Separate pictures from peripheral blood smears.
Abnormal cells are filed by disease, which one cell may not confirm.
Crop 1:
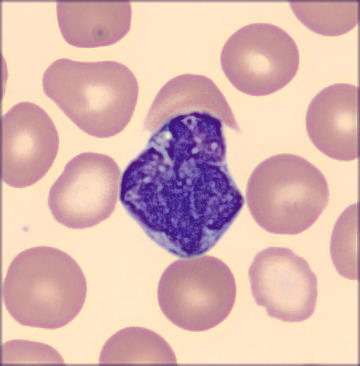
Follicular lymphoma cell.
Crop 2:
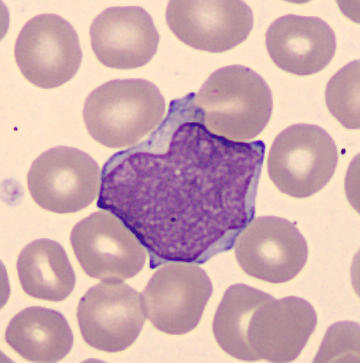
Mantle cell lymphoma cell.
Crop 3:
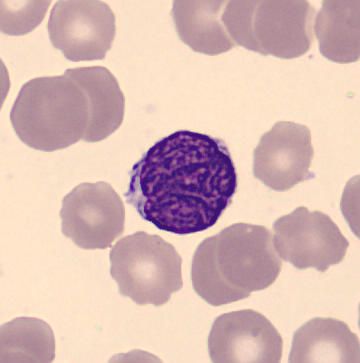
Sézary cell.
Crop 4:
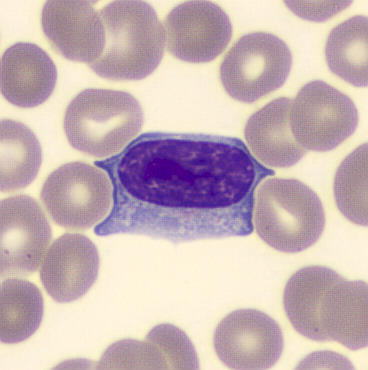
Hyperbasophilic/activated lymphocyte.